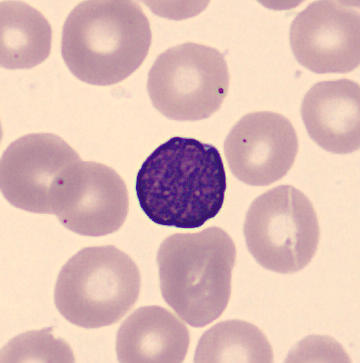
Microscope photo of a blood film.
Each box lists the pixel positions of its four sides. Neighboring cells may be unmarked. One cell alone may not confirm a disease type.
Follicular lymphoma cell: left=133, top=133, right=227, bottom=229